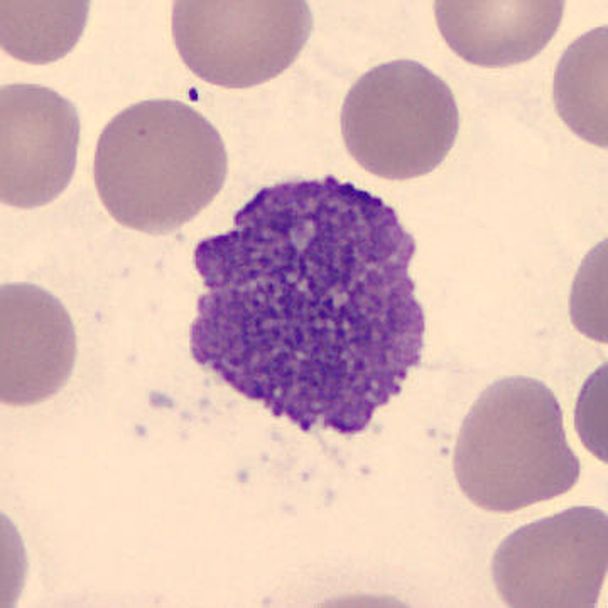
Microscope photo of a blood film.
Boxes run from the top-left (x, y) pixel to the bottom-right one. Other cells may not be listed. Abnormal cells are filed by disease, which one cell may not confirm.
Lysed cell: (190, 174) to (428, 436)